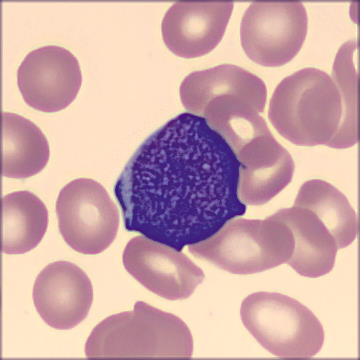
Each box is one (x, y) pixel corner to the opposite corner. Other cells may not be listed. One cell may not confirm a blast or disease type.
Microscope photo of a blood film.
Undifferentiated blast: (113, 112) to (244, 252)